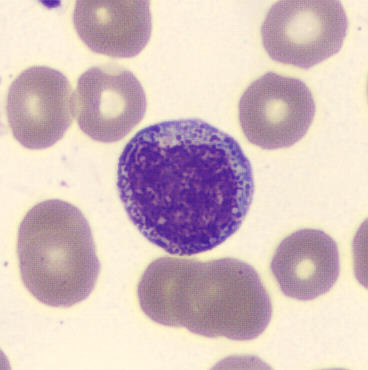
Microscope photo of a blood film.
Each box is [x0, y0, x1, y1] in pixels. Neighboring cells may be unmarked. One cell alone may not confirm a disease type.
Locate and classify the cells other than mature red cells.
Myelocyte: [114, 115, 258, 258]